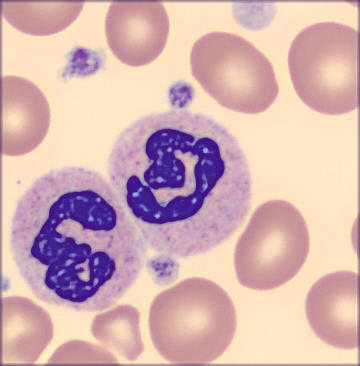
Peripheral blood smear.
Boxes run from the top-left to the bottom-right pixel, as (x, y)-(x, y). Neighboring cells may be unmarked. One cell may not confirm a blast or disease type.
(8, 164)-(144, 314): neutrophil
(106, 109)-(250, 259): neutrophil